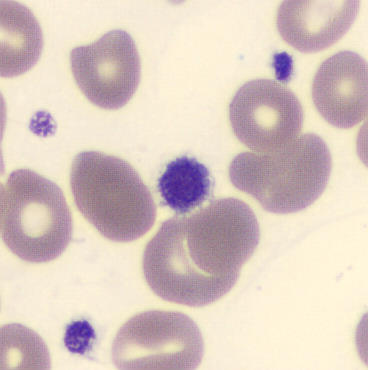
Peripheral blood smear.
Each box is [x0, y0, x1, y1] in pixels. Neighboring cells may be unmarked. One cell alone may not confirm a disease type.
[139, 142, 216, 214]: giant platelet